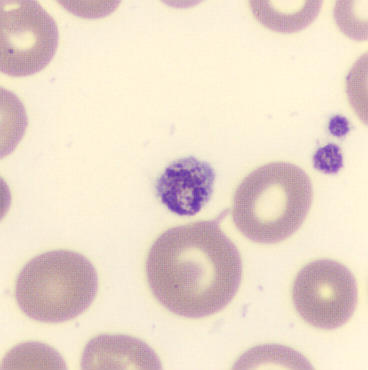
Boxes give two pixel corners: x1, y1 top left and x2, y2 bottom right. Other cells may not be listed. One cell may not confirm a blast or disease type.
Stained blood film.
Giant platelet: x1=146 y1=133 x2=228 y2=215